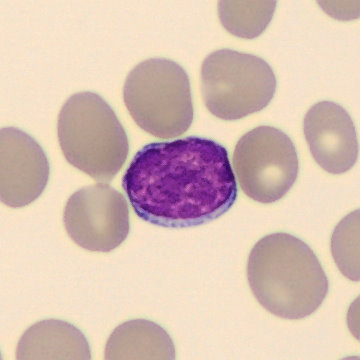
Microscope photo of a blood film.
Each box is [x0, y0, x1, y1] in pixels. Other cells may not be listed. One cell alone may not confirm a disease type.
[121, 133, 239, 231]: chronic lymphocytic leukemia cell